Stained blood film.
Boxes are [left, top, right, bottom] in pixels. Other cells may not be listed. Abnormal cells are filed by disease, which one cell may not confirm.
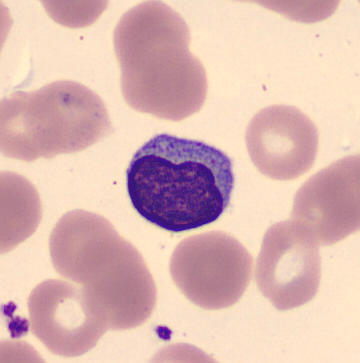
Lymphocyte: [125, 132, 236, 235]